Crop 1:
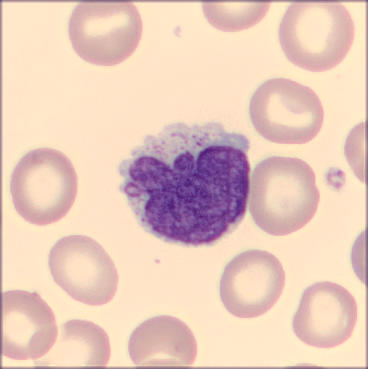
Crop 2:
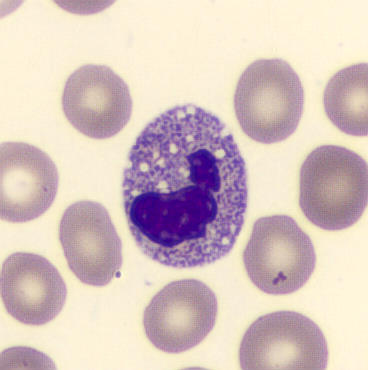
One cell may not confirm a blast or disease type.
Separate pictures from peripheral blood smears.
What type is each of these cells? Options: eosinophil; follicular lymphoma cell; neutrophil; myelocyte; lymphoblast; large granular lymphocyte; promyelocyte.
Crop 1: large granular lymphocyte
Crop 2: neutrophil